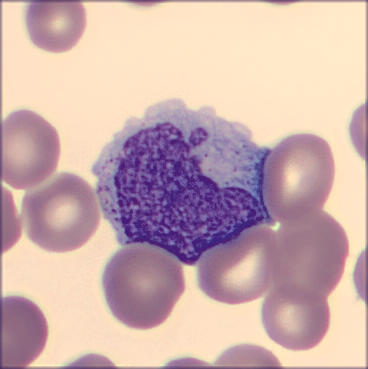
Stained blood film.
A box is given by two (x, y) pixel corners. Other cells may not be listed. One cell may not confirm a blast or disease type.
Monocyte: (91, 99)-(269, 268)